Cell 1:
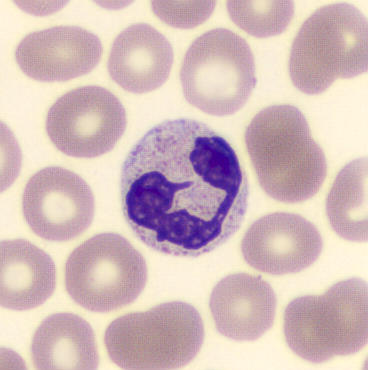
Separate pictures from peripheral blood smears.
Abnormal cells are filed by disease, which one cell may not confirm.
Neutrophil.
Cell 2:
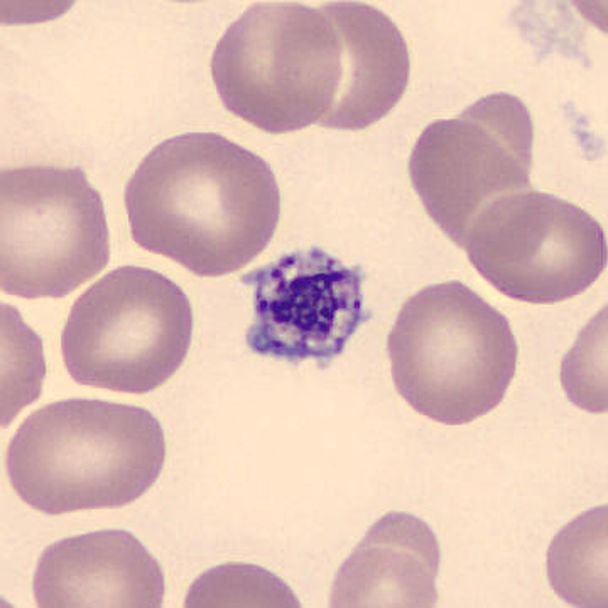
Giant platelet.
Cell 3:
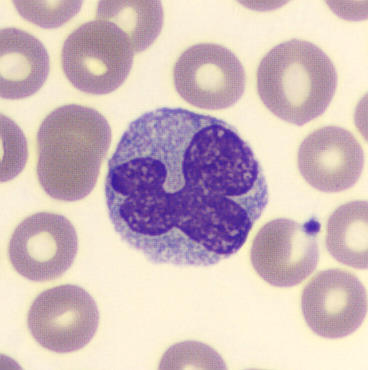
Monocyte.
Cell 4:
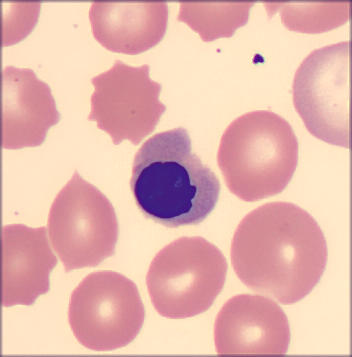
Erythroblast.